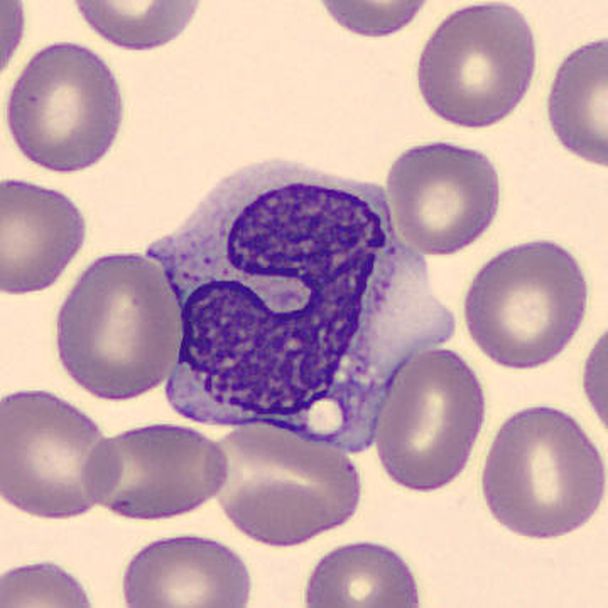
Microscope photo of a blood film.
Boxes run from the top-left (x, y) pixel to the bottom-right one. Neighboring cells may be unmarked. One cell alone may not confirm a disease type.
Monocyte: (149, 155) to (446, 462)